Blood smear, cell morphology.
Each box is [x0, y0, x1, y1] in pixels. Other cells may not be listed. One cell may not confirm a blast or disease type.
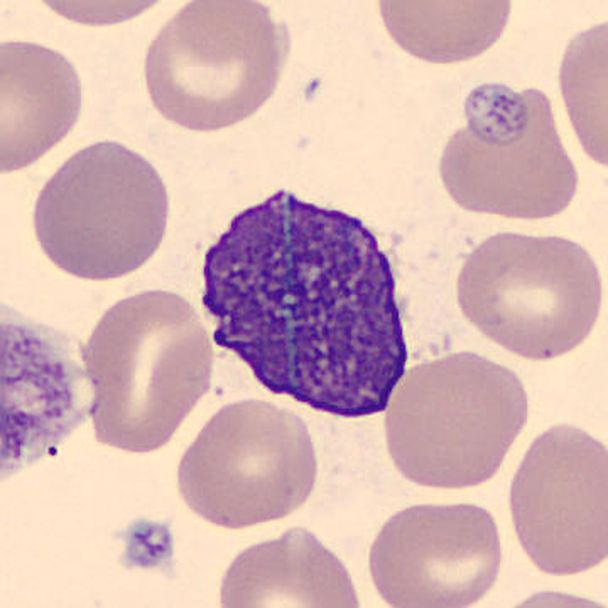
Lysed cell: [203, 187, 410, 418]